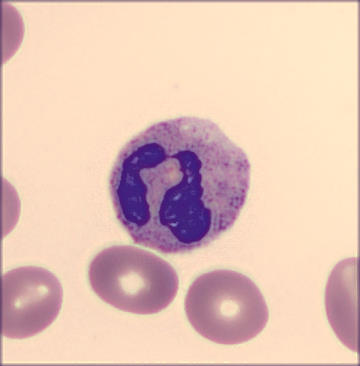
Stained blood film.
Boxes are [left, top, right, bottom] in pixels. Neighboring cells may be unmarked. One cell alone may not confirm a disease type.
Neutrophil: [107, 116, 249, 257]